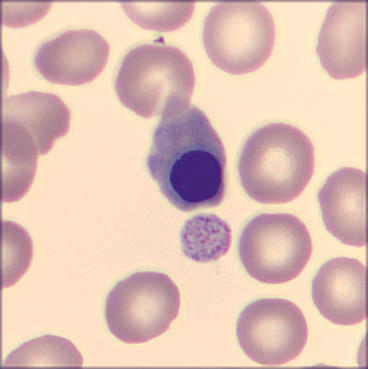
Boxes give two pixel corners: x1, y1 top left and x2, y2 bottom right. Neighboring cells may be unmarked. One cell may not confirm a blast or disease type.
Microscope photo of a blood film.
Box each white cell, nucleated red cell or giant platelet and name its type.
Erythroblast: x1=145 y1=103 x2=227 y2=212